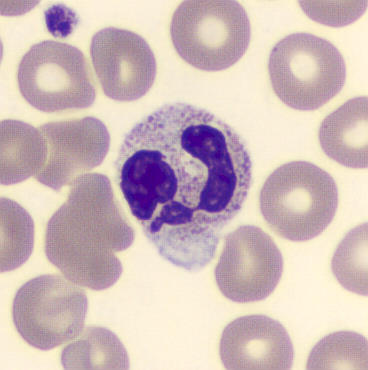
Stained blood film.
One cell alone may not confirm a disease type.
This is a neutrophil.